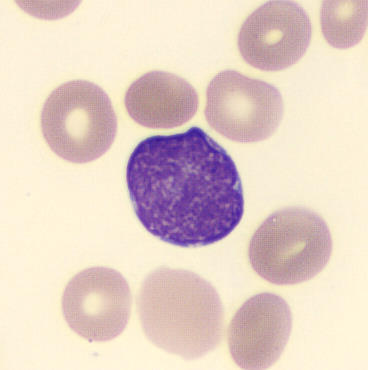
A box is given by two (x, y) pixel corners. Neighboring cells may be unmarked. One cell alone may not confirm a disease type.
Blood smear, cell morphology.
Mantle cell lymphoma cell: (123, 125)-(247, 250)